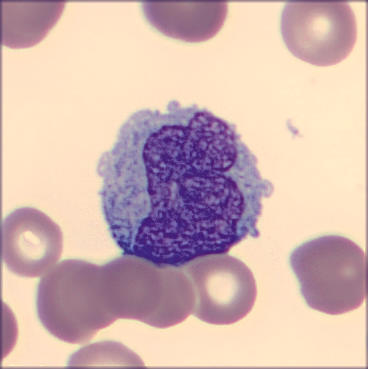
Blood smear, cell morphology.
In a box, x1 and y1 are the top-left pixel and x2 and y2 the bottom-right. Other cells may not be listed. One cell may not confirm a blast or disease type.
Monocyte: x1=95 y1=100 x2=265 y2=270